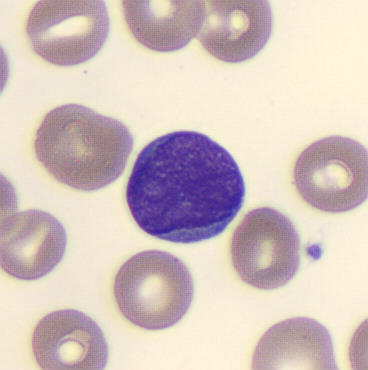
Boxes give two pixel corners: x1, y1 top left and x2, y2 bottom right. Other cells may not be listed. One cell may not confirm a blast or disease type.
Microscope photo of a blood film.
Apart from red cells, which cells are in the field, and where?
Myeloblast: x1=124 y1=127 x2=248 y2=247